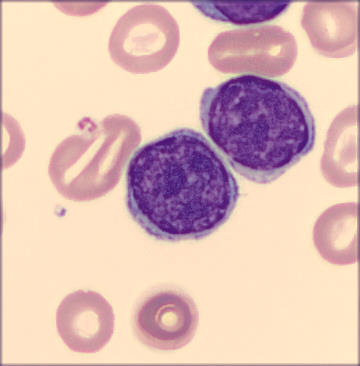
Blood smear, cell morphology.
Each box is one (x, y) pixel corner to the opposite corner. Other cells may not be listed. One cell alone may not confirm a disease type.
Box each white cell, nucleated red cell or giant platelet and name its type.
Chronic lymphocytic leukemia cell: (123, 126) to (239, 245)
Chronic lymphocytic leukemia cell: (199, 72) to (316, 184)